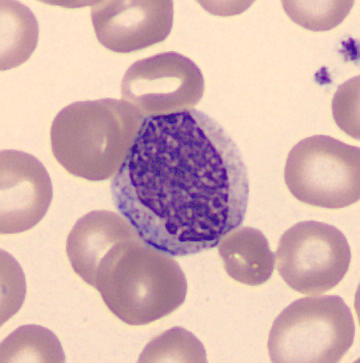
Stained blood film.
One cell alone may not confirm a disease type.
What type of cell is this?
Myelocyte.